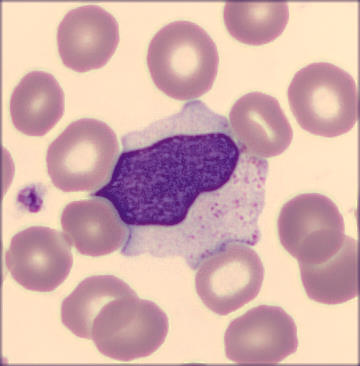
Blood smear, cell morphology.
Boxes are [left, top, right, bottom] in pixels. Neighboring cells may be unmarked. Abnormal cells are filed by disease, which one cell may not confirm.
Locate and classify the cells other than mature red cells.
Large granular lymphocyte: [97, 101, 269, 269]